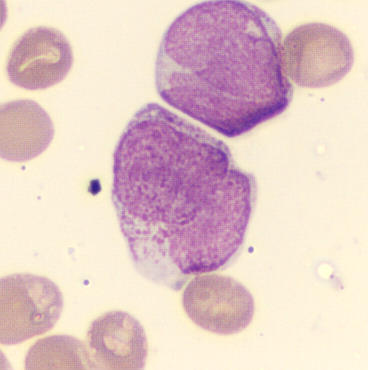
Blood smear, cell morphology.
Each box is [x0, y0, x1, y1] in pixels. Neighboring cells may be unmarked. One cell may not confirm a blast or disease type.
[108, 99, 257, 292]: acute promyelocytic leukemia (AML-M3) cell